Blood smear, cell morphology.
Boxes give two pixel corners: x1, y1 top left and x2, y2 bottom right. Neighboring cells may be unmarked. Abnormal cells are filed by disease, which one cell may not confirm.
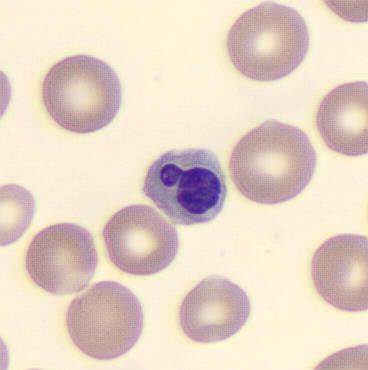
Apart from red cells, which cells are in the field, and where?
Erythroblast: x1=140 y1=145 x2=230 y2=225